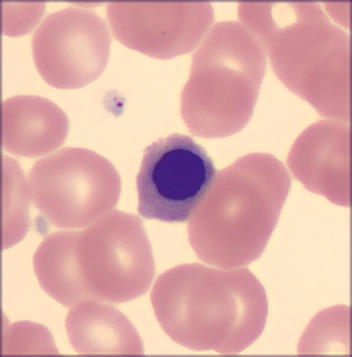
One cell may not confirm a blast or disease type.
Peripheral blood smear.
Erythroblast.